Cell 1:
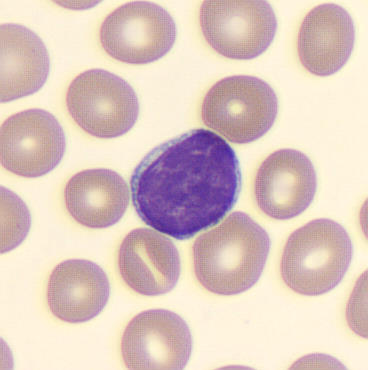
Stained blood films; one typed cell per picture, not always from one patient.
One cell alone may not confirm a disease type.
Chronic lymphocytic leukemia cell.
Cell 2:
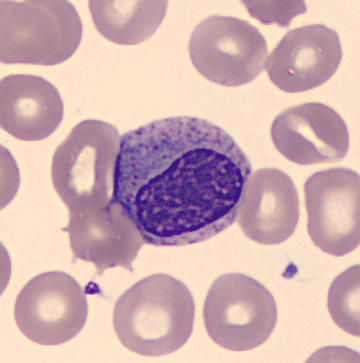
Myelocyte.
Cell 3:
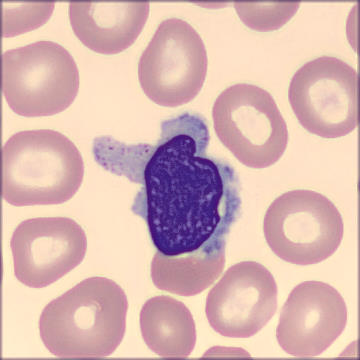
Large granular lymphocyte.
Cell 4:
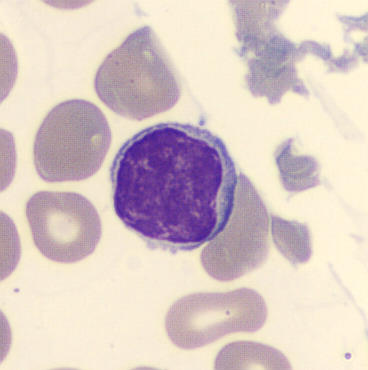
Chronic lymphocytic leukemia cell.
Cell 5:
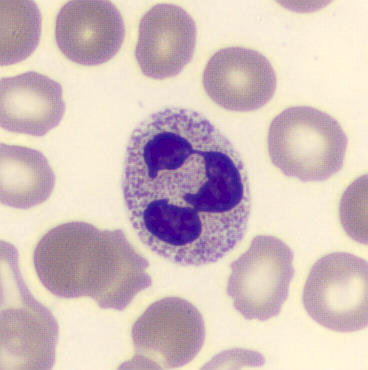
Neutrophil.
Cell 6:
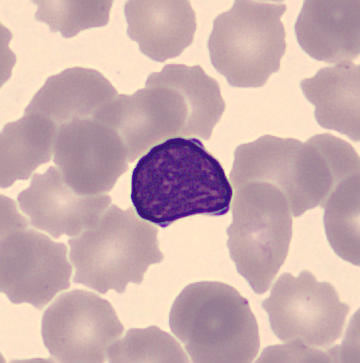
Follicular lymphoma cell.
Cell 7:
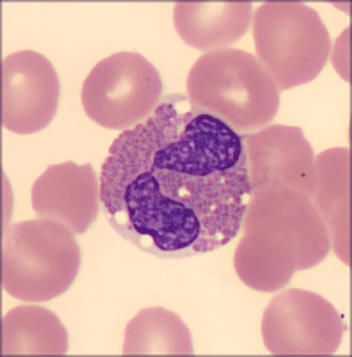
Eosinophil.
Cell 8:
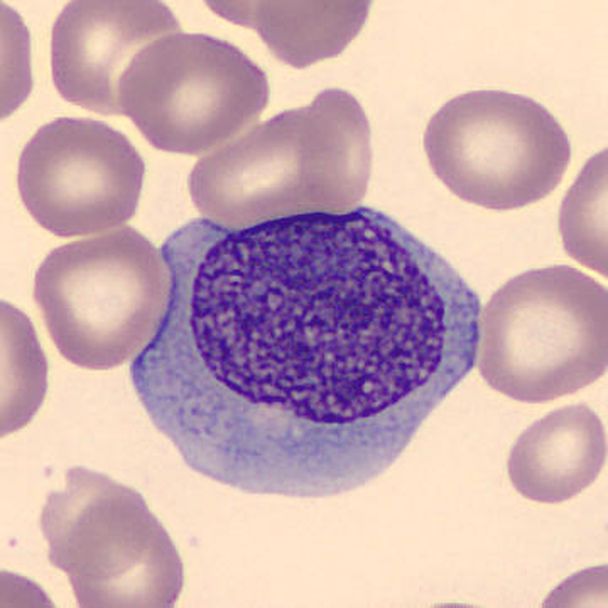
Monoblast.